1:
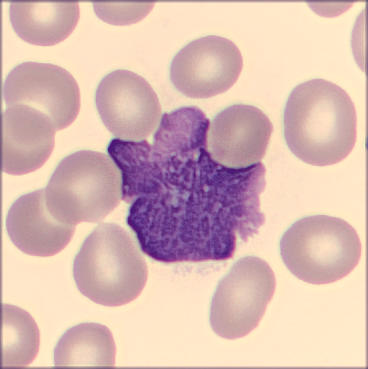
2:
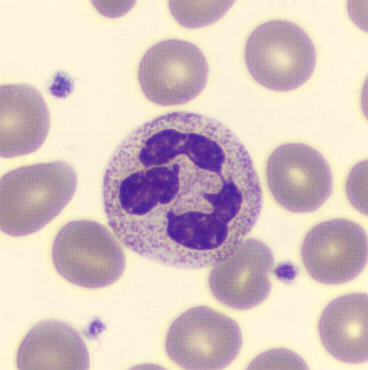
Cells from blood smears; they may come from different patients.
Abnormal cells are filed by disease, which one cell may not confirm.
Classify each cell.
1: lysed cell
2: neutrophil